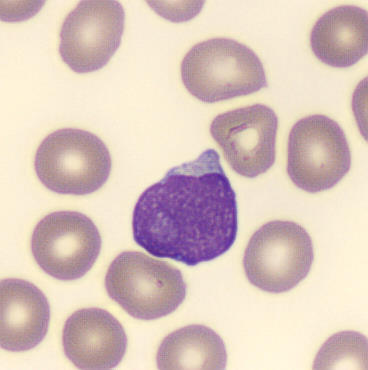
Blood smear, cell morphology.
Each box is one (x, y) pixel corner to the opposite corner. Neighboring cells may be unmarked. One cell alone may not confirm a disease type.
Undifferentiated blast: (129, 147) to (241, 267)